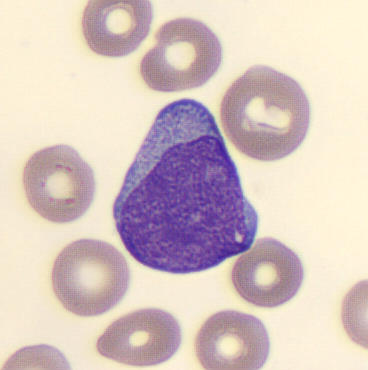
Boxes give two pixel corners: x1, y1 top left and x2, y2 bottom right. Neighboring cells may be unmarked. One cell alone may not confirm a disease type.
Stained blood film.
Myeloblast: x1=110 y1=99 x2=260 y2=277